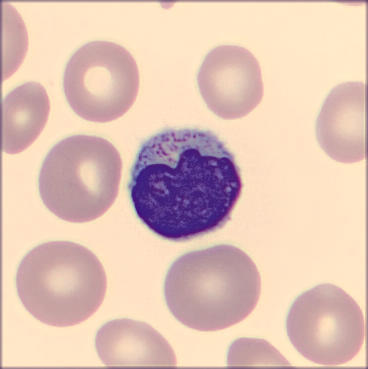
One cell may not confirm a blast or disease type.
Microscope photo of a blood film.
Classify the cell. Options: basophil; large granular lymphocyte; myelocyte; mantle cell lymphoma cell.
Large granular lymphocyte.